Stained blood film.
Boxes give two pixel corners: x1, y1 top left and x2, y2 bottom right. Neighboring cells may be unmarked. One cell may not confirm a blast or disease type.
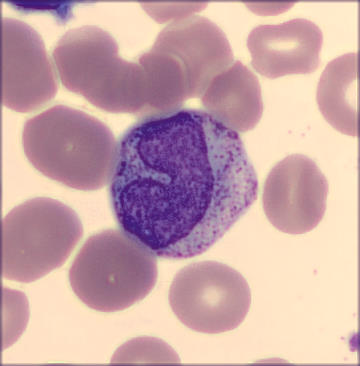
Metamyelocyte: x1=0 y1=0 x2=78 y2=16
Metamyelocyte: x1=106 y1=108 x2=256 y2=261